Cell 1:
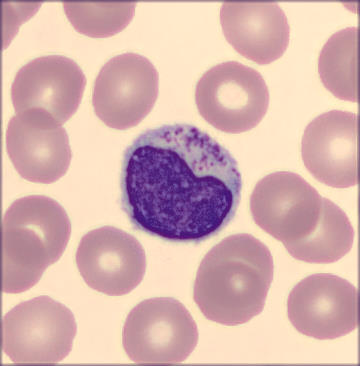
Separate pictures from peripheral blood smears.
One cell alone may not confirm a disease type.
Large granular lymphocyte.
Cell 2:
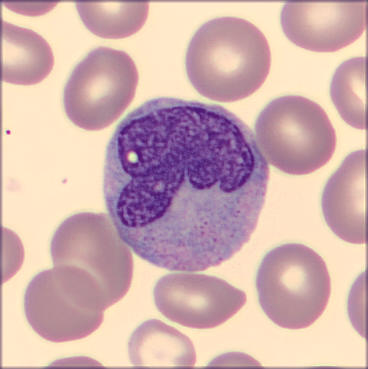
Monocyte.
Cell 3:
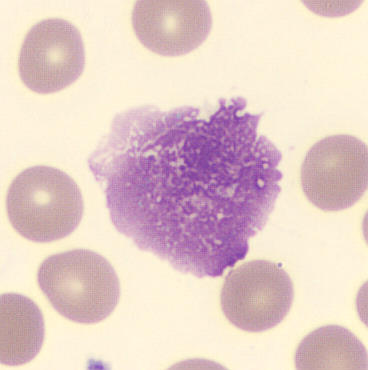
Lysed cell.